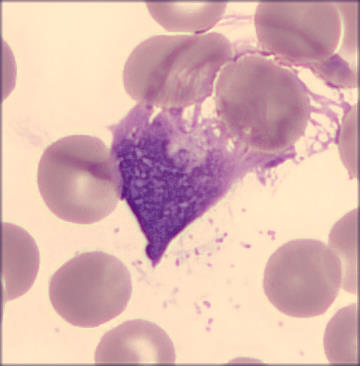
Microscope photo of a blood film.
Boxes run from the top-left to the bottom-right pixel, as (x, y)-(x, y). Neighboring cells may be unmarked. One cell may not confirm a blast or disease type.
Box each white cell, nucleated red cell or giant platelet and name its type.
Lysed cell: (108, 103)-(235, 267)